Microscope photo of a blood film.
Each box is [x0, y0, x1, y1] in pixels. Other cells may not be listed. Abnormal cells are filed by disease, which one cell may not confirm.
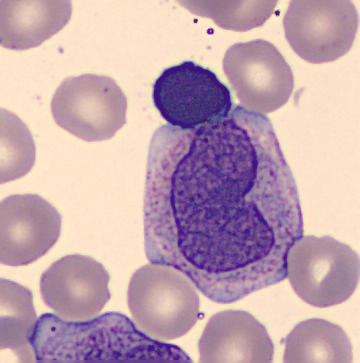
Acute promyelocytic leukemia (AML-M3) cell: [142, 105, 301, 302]